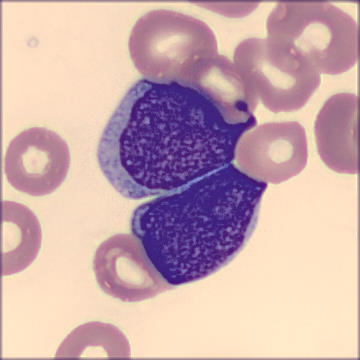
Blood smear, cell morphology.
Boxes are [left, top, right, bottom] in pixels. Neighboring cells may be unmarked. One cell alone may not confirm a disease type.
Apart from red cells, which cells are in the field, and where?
Undifferentiated blast: [94, 71, 254, 202]
Undifferentiated blast: [129, 163, 267, 286]